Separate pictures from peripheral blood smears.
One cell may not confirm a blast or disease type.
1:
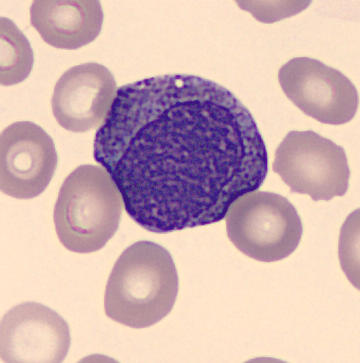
Promyelocyte.
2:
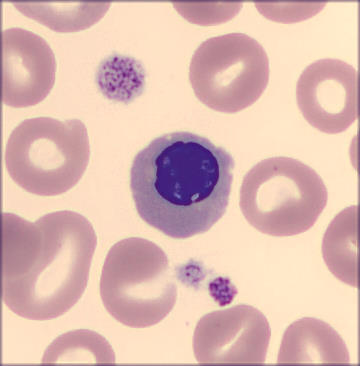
Erythroblast.
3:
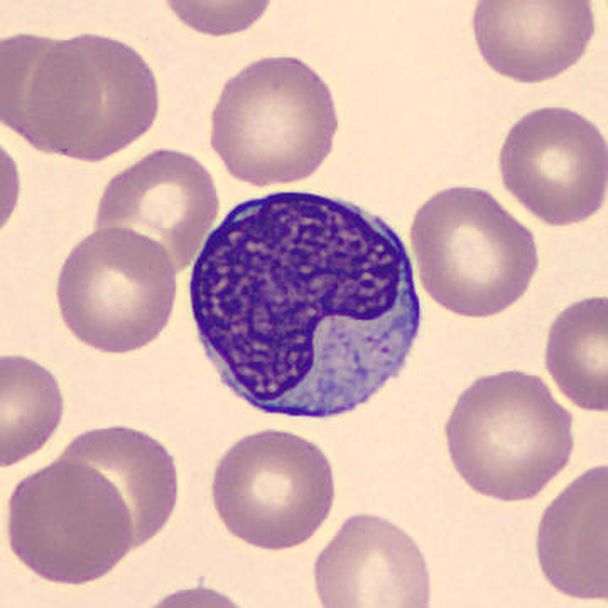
Marginal zone lymphoma cell.